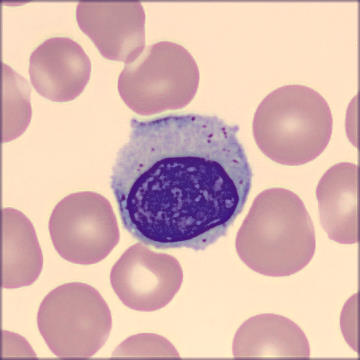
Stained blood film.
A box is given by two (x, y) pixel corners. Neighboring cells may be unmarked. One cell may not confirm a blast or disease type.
Large granular lymphocyte: (110, 111)-(252, 254)